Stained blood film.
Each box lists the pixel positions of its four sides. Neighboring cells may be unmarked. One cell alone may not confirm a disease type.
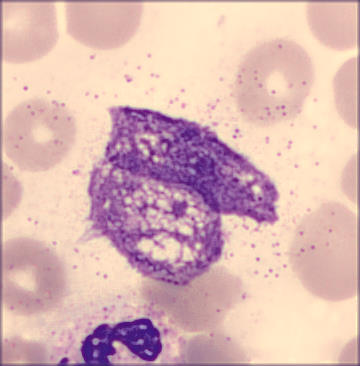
Lysed cell: left=85, top=107, right=268, bottom=286